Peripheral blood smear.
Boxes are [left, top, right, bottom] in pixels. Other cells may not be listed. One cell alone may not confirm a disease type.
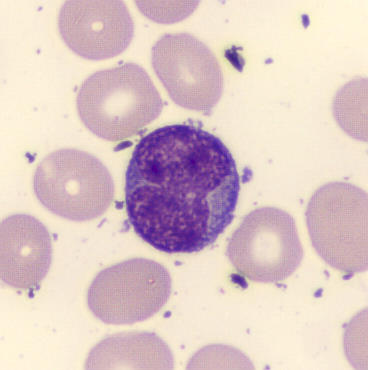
[122, 120, 241, 257]: lymphoblast